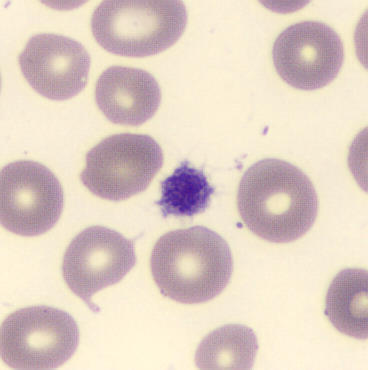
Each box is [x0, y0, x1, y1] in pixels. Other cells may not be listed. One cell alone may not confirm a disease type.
Stained blood film.
[155, 163, 214, 220]: giant platelet